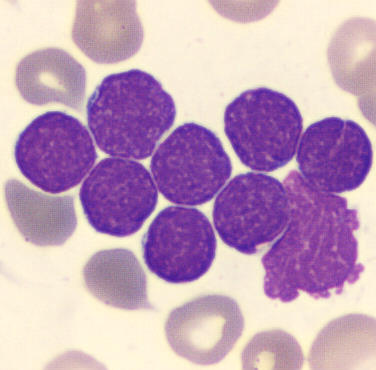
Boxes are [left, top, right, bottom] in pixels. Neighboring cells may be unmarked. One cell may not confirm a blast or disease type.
Blood smear, cell morphology.
9 cells are marked: follicular lymphoma cell (8) and lysed cell (1).
[1, 99, 85, 193]: follicular lymphoma cell
[49, 151, 168, 232]: follicular lymphoma cell
[86, 66, 175, 159]: follicular lymphoma cell
[126, 200, 220, 284]: follicular lymphoma cell
[157, 116, 216, 197]: follicular lymphoma cell
[209, 170, 276, 237]: follicular lymphoma cell
[222, 84, 303, 170]: follicular lymphoma cell
[266, 185, 362, 284]: lysed cell
[304, 99, 363, 193]: follicular lymphoma cell